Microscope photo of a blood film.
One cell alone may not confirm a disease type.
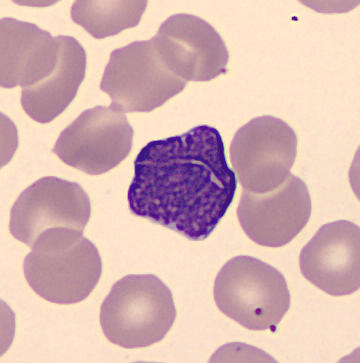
Classified as a follicular lymphoma cell.